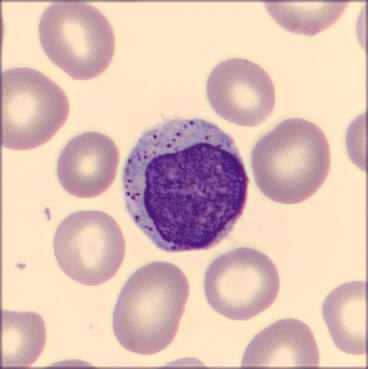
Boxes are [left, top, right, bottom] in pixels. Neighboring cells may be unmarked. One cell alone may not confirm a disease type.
Microscope photo of a blood film.
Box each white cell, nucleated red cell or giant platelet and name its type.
Large granular lymphocyte: [120, 118, 249, 253]